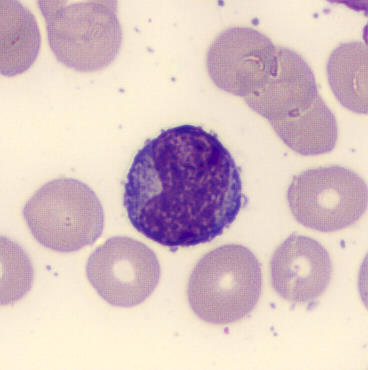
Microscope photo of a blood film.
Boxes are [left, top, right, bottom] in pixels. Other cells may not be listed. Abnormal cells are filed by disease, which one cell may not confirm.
Lymphoblast: [119, 120, 246, 251]